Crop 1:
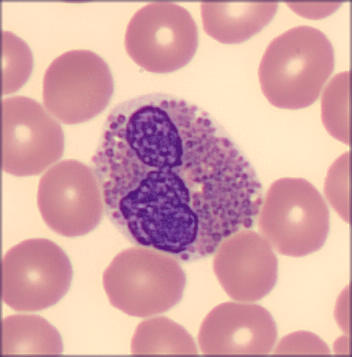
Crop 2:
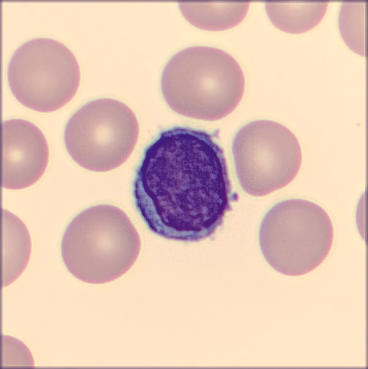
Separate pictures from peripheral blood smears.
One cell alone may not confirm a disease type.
Crop 1: eosinophil
Crop 2: lymphocyte